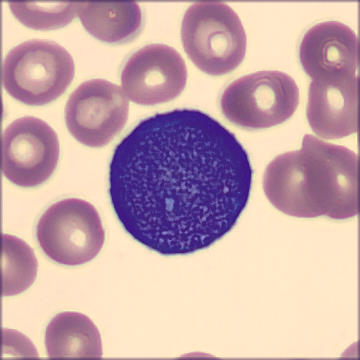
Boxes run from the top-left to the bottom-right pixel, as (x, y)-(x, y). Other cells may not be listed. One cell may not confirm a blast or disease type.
Microscope photo of a blood film.
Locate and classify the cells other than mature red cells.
Acute promyelocytic leukemia (AML-M3) cell: (106, 107)-(255, 256)